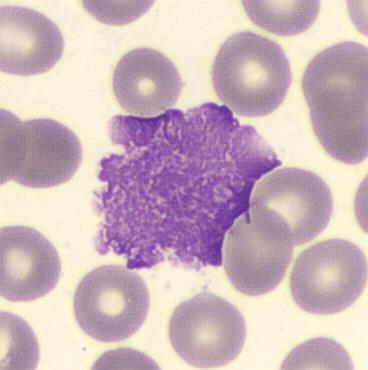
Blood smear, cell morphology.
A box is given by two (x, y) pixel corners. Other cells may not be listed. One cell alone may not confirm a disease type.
(89, 102)-(277, 274): lysed cell